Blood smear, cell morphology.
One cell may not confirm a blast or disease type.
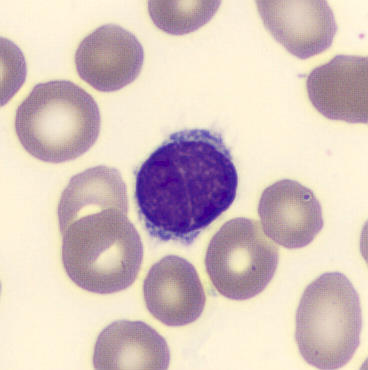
Lymphocyte.